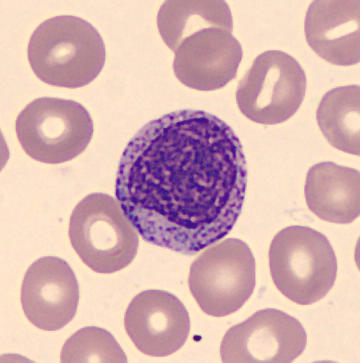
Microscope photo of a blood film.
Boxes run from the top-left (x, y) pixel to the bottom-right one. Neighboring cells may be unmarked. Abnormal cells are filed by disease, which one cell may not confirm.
Myelocyte: (112, 105) to (250, 255)